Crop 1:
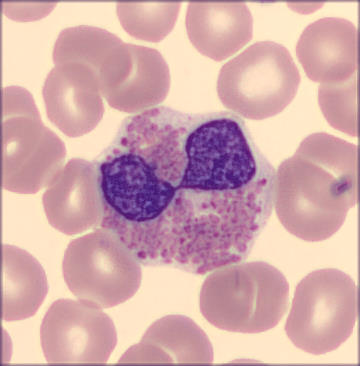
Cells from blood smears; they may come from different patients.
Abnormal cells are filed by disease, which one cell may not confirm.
Eosinophil.
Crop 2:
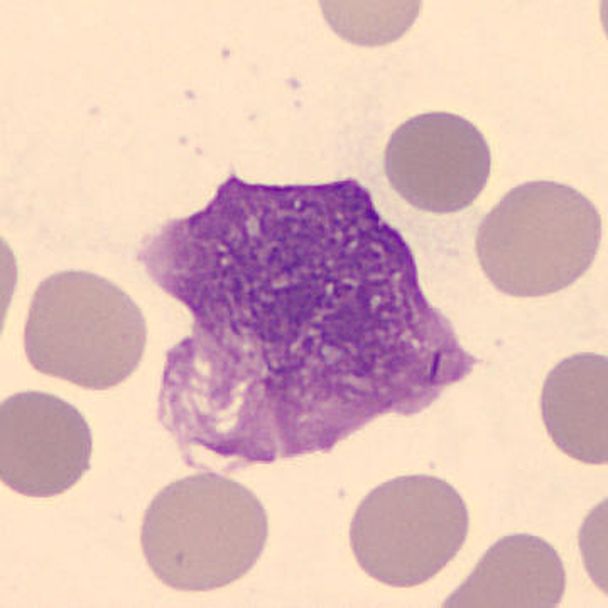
Lysed cell.
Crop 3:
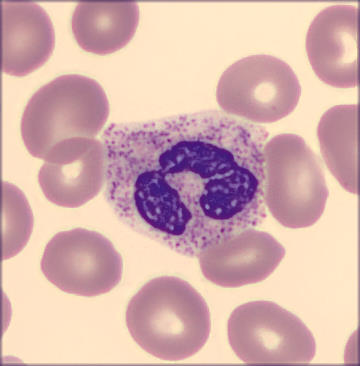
Neutrophil.
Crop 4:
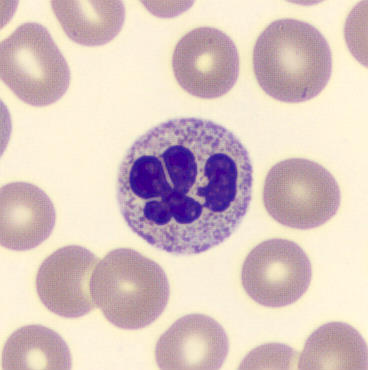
Neutrophil.